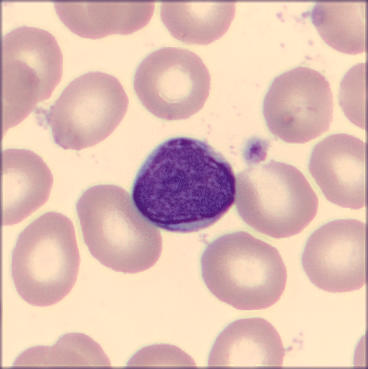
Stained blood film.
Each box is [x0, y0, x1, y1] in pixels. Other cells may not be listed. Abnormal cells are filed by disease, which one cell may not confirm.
Lymphocyte: [130, 134, 235, 233]